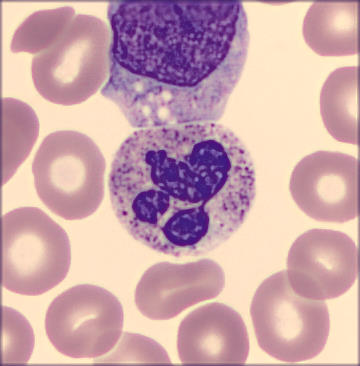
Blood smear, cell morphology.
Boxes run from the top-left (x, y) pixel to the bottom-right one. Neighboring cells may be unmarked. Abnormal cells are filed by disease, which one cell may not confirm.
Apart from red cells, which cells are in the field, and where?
Myelocyte: (68, 0) to (253, 119)
Neutrophil: (107, 118) to (257, 260)